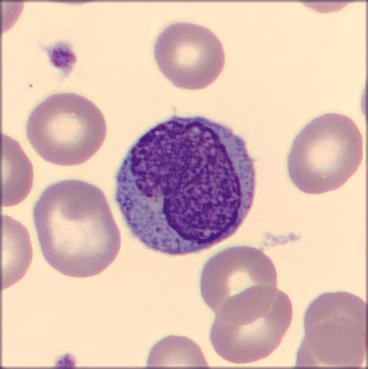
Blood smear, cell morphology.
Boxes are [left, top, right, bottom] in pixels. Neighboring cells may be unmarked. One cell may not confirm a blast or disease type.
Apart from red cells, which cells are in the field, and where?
Monocyte: [112, 114, 256, 258]